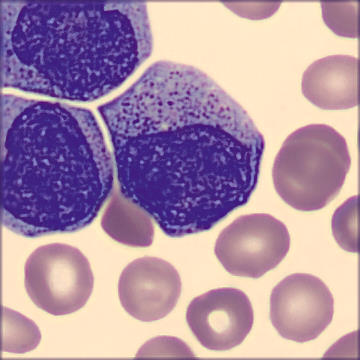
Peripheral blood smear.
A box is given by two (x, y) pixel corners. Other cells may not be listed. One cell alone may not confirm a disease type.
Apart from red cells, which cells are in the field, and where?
Acute promyelocytic leukemia (AML-M3) cell: (0, 0)-(186, 78)
Acute promyelocytic leukemia (AML-M3) cell: (4, 95)-(87, 263)
Acute promyelocytic leukemia (AML-M3) cell: (100, 60)-(268, 236)
3 cells are marked: acute promyelocytic leukemia (AML-M3) cell (3).